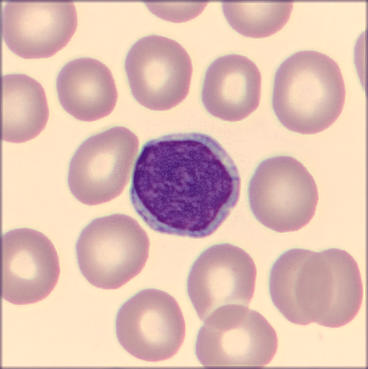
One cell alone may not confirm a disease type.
Peripheral blood smear.
Cell type: lymphocyte.